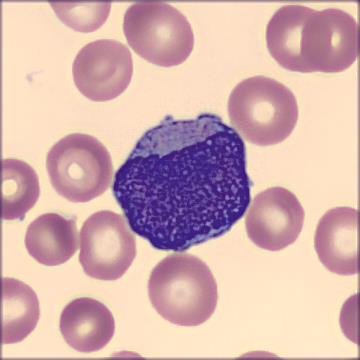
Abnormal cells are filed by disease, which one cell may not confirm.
Stained blood film.
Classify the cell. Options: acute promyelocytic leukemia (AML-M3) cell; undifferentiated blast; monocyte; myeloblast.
Acute promyelocytic leukemia (AML-M3) cell.